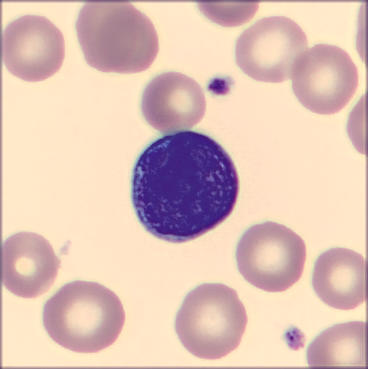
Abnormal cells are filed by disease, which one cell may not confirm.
Peripheral blood smear.
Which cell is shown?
Lymphoblast.